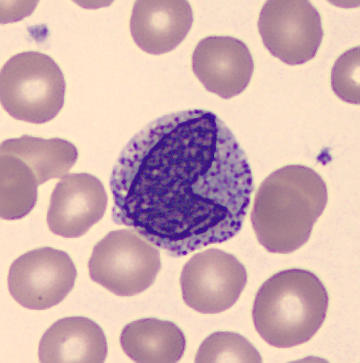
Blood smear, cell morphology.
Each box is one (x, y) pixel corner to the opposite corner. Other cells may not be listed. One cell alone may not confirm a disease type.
(108, 105) to (253, 256): metamyelocyte